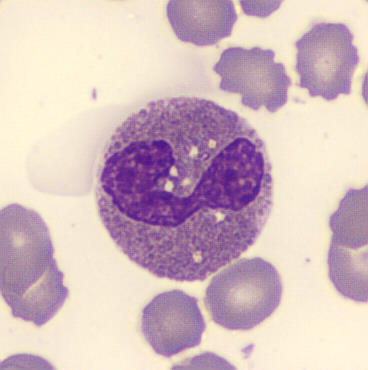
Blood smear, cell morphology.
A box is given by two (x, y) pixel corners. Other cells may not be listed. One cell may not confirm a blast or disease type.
Eosinophil: (92, 93)-(278, 283)